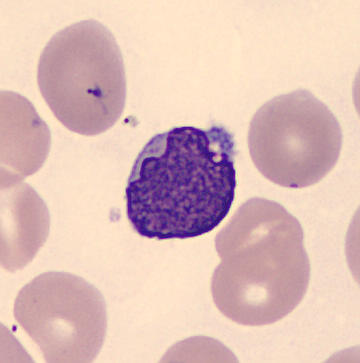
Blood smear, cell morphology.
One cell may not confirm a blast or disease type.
Classified as a lymphocyte.